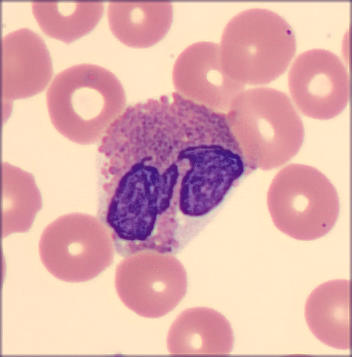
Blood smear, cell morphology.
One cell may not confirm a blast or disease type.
Cell type: eosinophil.